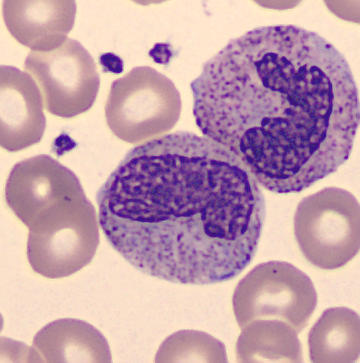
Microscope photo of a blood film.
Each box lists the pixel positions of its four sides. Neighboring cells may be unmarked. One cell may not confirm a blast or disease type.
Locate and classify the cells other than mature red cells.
Metamyelocyte: left=94, top=130, right=266, bottom=286
Metamyelocyte: left=190, top=24, right=357, bottom=194